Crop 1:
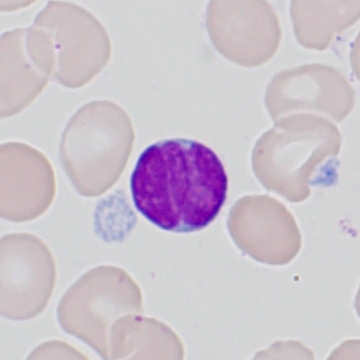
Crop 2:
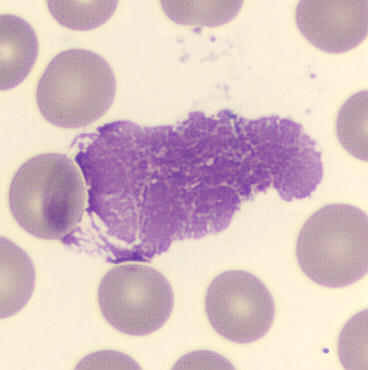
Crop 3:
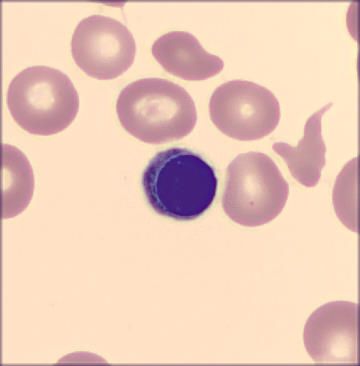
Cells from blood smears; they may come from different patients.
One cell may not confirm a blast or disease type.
Crop 1: follicular lymphoma cell
Crop 2: lysed cell
Crop 3: erythroblast